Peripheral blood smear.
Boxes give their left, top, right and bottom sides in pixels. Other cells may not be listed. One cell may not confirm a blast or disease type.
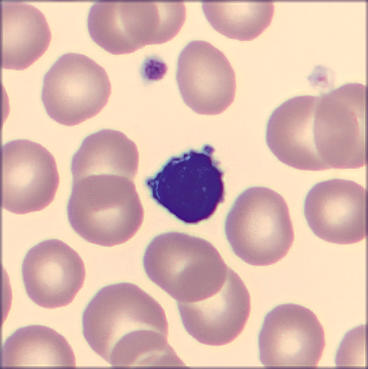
Lymphocyte: left=145, top=143, right=225, bottom=222